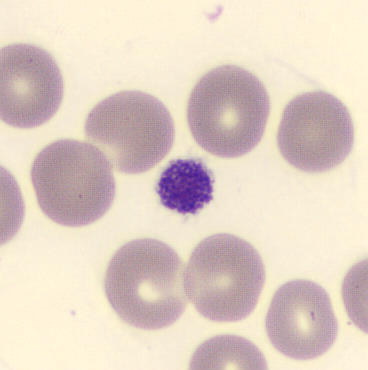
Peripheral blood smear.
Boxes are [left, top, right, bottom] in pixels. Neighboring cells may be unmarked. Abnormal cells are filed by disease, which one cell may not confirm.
Giant platelet: [153, 155, 215, 216]